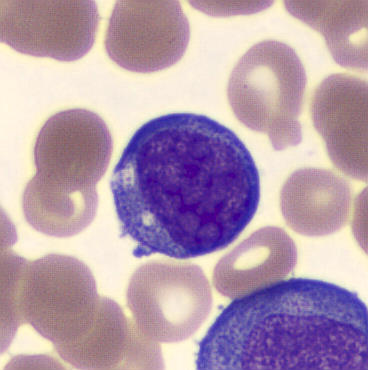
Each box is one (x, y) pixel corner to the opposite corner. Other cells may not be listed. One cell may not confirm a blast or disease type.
Microscope photo of a blood film.
Monoblast: (109, 110) to (263, 260)
Monoblast: (210, 268) to (365, 357)